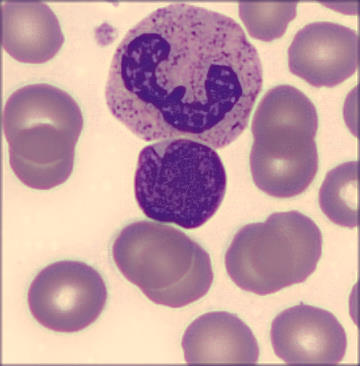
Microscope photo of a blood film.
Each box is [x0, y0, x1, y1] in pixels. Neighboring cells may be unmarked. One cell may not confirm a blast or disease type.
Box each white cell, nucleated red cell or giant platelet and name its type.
Neutrophil: [81, 10, 273, 124]
Follicular lymphoma cell: [129, 135, 227, 229]